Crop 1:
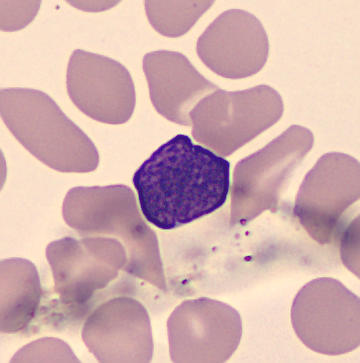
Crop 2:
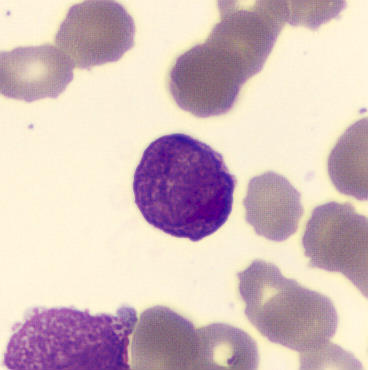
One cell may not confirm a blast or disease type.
Separate pictures from peripheral blood smears.
Crop 1: follicular lymphoma cell
Crop 2: acute promyelocytic leukemia (AML-M3) cell